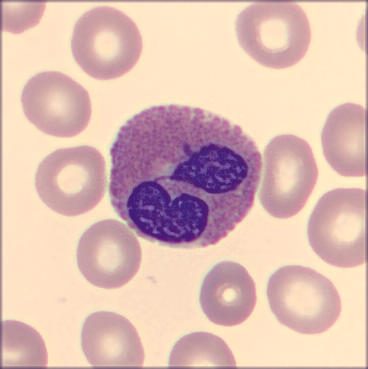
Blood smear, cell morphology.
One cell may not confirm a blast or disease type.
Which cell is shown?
Eosinophil.